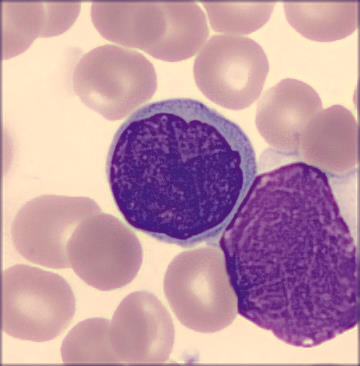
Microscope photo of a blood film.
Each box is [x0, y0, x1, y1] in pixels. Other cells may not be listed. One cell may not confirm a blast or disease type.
Sézary cell: [103, 97, 255, 247]
Lysed cell: [217, 173, 347, 346]